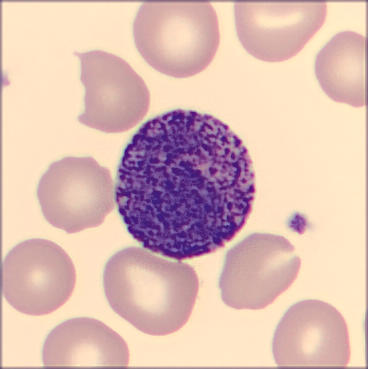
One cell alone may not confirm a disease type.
Microscope photo of a blood film.
This is a basophil.